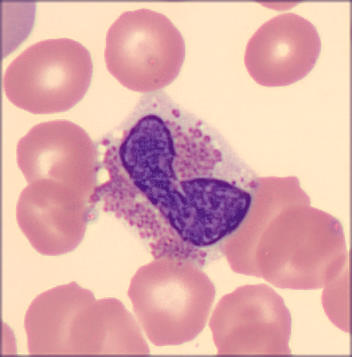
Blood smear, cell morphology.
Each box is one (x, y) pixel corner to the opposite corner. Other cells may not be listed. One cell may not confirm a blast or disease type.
Eosinophil: (98, 92) to (257, 270)